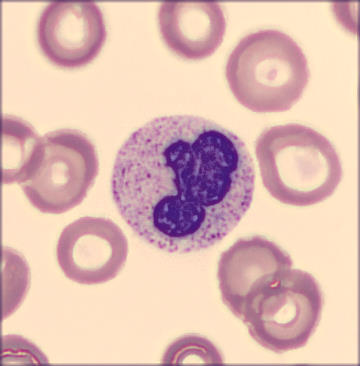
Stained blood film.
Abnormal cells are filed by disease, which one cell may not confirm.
Classified as a neutrophil.